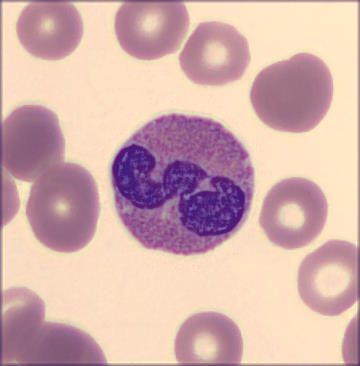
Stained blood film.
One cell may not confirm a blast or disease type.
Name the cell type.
The cell is an eosinophil.